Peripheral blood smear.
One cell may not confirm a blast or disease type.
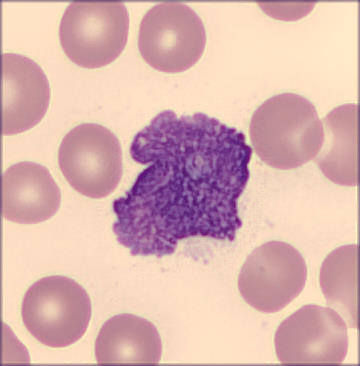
The cell is a lysed cell.